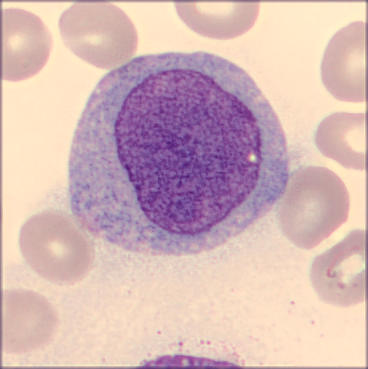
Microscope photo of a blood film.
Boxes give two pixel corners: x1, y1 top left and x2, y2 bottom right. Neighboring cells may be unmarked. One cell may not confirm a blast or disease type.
x1=69 y1=48 x2=290 y2=259: monoblast